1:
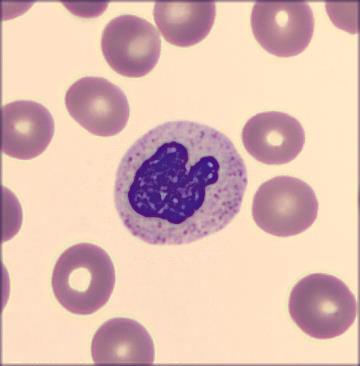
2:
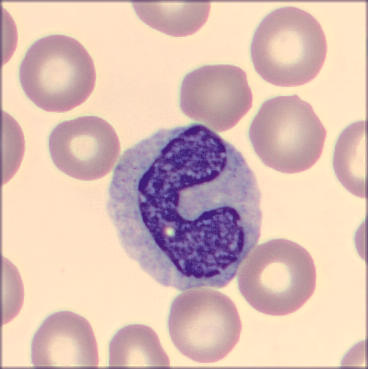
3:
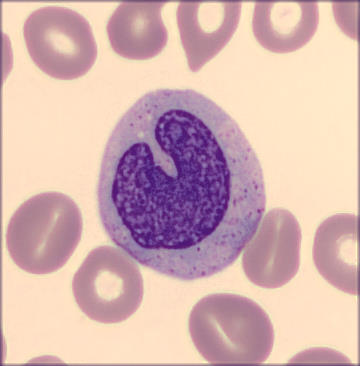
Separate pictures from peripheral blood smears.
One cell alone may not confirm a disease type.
1: neutrophil
2: monocyte
3: monocyte